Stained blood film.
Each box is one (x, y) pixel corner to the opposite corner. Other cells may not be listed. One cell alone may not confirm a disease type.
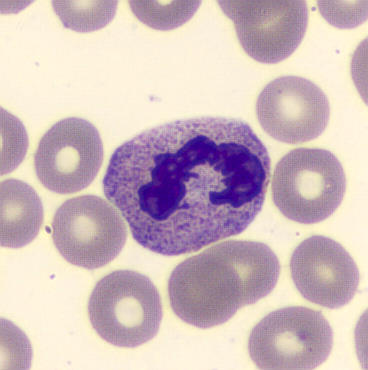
Neutrophil: (101, 113) to (273, 259)